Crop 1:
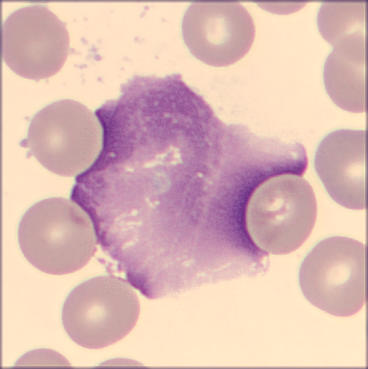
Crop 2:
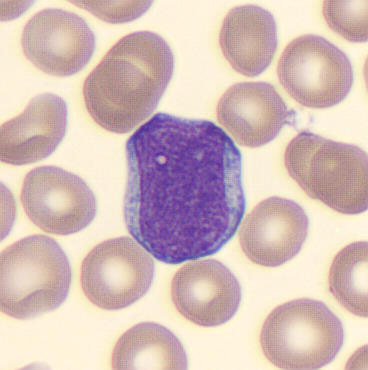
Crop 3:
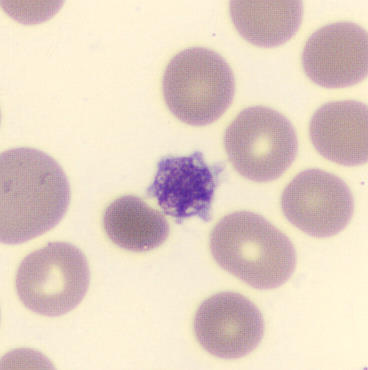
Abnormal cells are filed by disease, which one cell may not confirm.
Cells from blood smears; they may come from different patients.
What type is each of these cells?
Crop 1: lysed cell
Crop 2: mantle cell lymphoma cell
Crop 3: giant platelet